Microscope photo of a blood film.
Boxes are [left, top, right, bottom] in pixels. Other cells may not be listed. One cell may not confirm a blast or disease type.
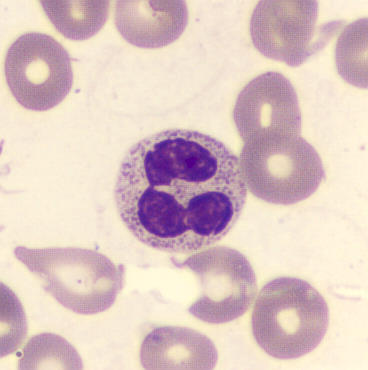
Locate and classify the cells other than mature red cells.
Neutrophil: [111, 125, 247, 254]